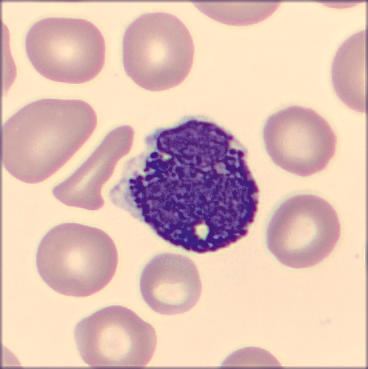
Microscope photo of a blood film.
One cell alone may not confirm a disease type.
The cell is a basophil.